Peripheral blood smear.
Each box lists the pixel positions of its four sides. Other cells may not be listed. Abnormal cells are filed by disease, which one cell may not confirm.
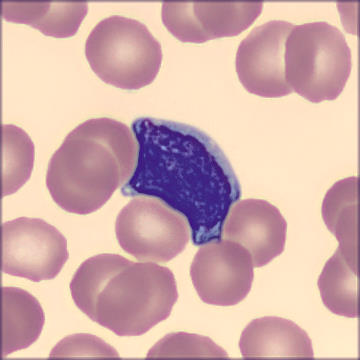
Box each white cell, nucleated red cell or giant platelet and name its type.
Chronic lymphocytic leukemia cell: left=124, top=114, right=241, bottom=244